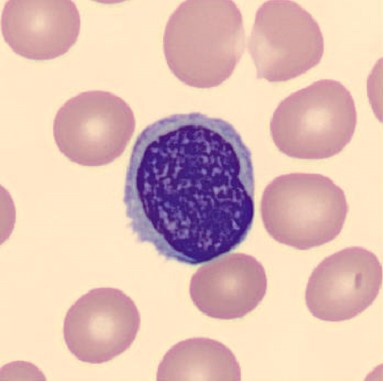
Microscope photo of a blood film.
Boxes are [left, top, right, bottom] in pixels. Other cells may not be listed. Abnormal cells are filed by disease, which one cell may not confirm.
Mantle cell lymphoma cell: [123, 107, 256, 268]